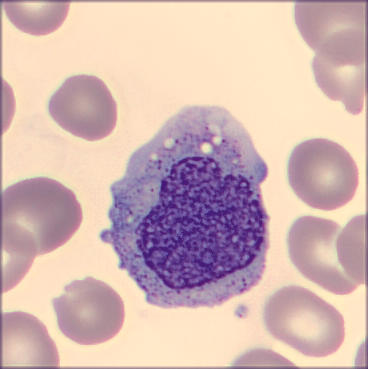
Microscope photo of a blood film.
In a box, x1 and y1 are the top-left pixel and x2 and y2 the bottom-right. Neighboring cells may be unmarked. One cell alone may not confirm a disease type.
x1=104 y1=104 x2=270 y2=309: monocyte